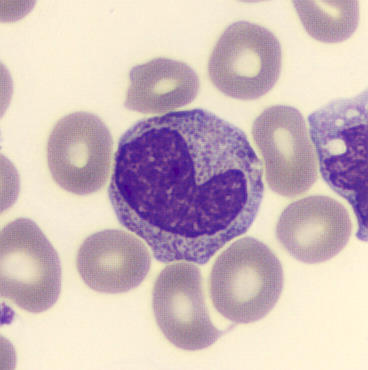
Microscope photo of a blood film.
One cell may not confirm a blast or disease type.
Cell type: metamyelocyte.